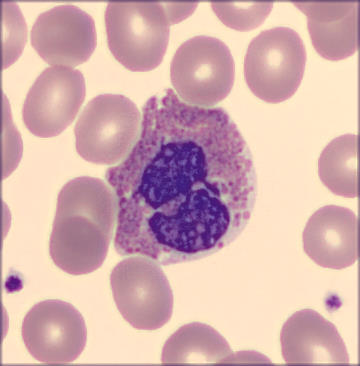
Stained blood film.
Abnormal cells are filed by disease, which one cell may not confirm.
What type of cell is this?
The cell is an eosinophil.